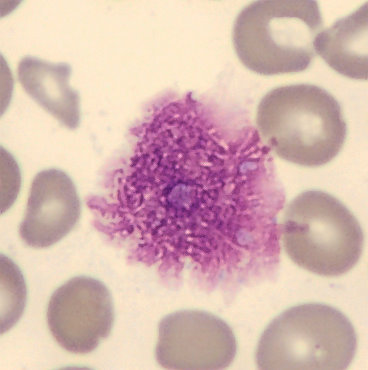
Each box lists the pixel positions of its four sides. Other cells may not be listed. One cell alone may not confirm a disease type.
Stained blood film.
Lysed cell: left=87, top=87, right=284, bottom=299